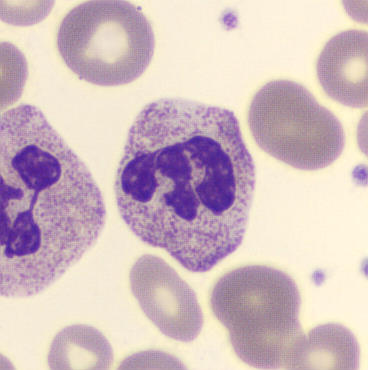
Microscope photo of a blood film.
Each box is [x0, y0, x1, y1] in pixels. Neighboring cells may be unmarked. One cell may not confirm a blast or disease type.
Neutrophil: [112, 97, 263, 256]